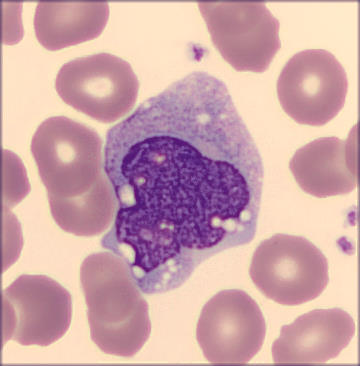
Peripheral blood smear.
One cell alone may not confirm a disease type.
Cell type: monocyte.